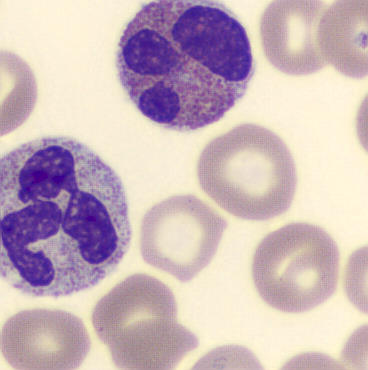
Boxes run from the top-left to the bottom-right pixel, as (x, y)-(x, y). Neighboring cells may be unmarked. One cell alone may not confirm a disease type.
Blood smear, cell morphology.
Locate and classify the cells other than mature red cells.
Neutrophil: (0, 134)-(135, 299)
Eosinophil: (113, 0)-(256, 133)